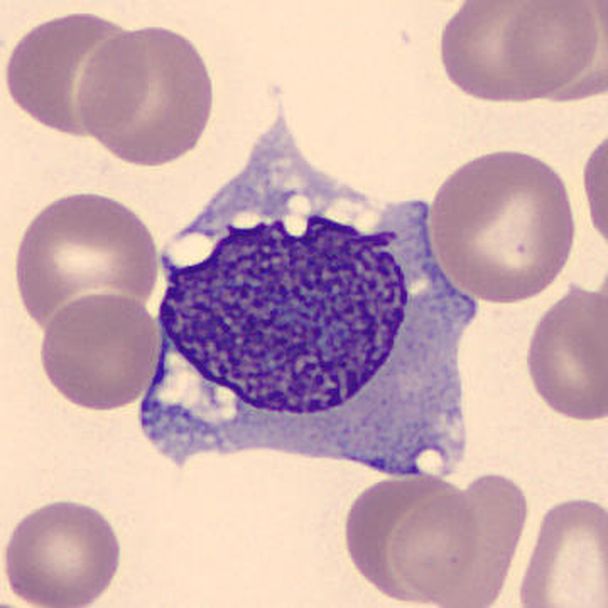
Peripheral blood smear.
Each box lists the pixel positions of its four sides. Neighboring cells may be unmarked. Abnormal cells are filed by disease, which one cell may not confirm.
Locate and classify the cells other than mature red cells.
Monocyte: left=145, top=124, right=472, bottom=478